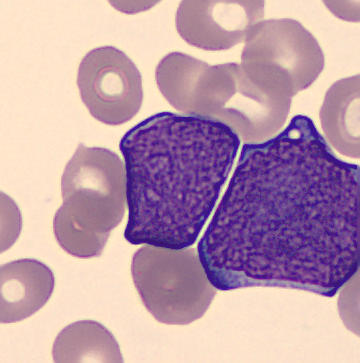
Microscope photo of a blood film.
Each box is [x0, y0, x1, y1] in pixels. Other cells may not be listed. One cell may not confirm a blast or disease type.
Myeloblast: [120, 108, 240, 249]
Myeloblast: [196, 116, 358, 298]